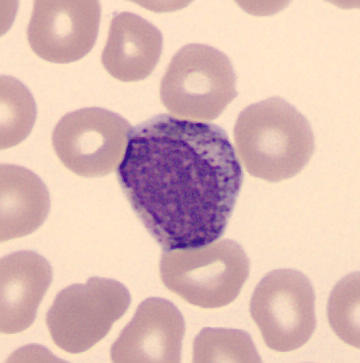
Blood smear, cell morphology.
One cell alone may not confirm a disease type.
The cell is a myelocyte.